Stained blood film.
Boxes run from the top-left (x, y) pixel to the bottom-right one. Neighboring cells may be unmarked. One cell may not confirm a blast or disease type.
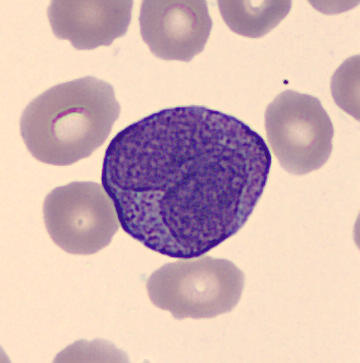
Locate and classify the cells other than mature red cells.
Acute promyelocytic leukemia (AML-M3) cell: (101, 102) to (272, 259)